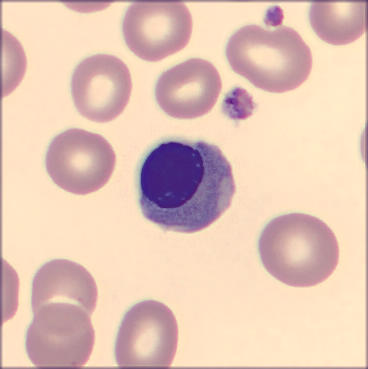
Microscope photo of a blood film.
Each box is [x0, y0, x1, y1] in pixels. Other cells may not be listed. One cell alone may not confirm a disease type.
[134, 133, 234, 232]: erythroblast